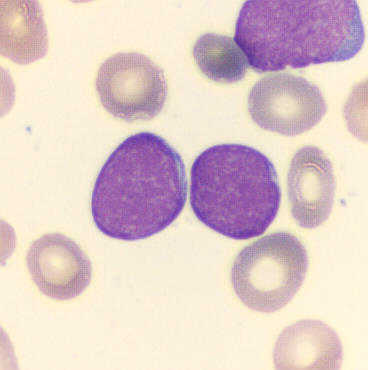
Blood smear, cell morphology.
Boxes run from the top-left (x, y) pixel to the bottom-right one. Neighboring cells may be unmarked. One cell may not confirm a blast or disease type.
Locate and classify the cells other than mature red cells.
Lymphoblast: (88, 128) to (188, 243)
Lymphoblast: (187, 138) to (282, 241)
Lymphoblast: (230, 0) to (366, 65)
3 cells are marked: lymphoblast (3).